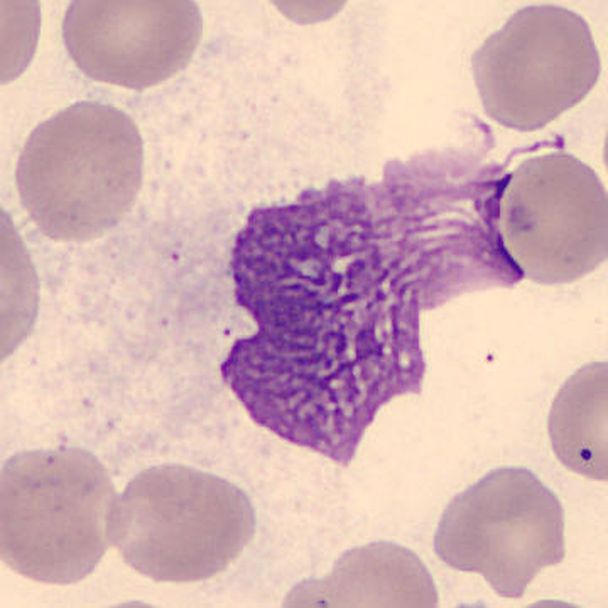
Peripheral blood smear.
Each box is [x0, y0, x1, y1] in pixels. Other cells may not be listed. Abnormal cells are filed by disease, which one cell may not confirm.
Lysed cell: [219, 152, 506, 474]